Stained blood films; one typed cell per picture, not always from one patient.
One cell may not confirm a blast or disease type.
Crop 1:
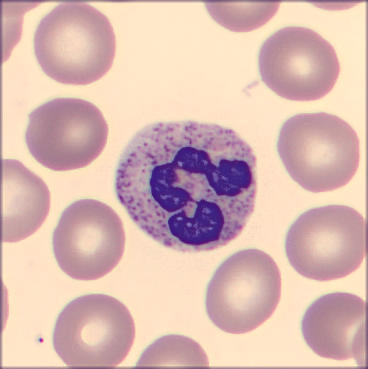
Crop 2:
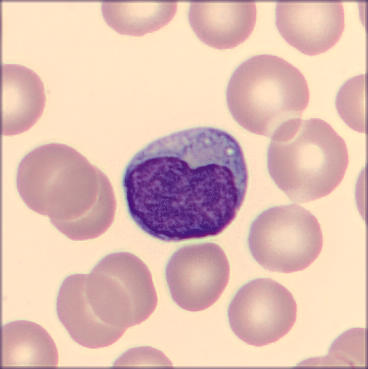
Crop 1: neutrophil
Crop 2: lymphocyte